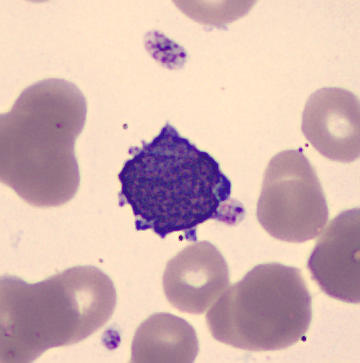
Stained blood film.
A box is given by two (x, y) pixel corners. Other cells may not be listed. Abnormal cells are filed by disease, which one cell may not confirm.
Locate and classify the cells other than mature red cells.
Acute promyelocytic leukemia (AML-M3) cell: (117, 124)-(232, 238)